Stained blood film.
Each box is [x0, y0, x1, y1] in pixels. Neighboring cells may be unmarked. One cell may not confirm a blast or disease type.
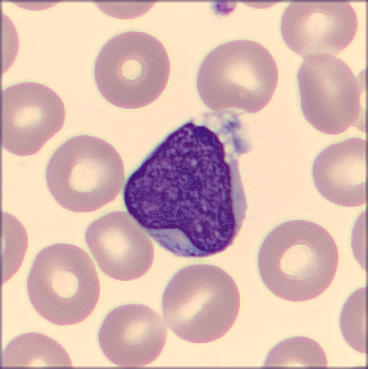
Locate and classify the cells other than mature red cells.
Chronic lymphocytic leukemia cell: [123, 116, 249, 261]